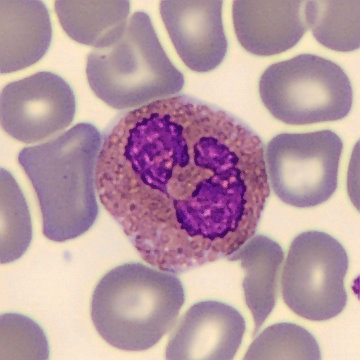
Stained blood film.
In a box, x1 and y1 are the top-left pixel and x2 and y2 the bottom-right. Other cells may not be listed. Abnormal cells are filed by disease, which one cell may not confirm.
Eosinophil: x1=91 y1=91 x2=274 y2=274